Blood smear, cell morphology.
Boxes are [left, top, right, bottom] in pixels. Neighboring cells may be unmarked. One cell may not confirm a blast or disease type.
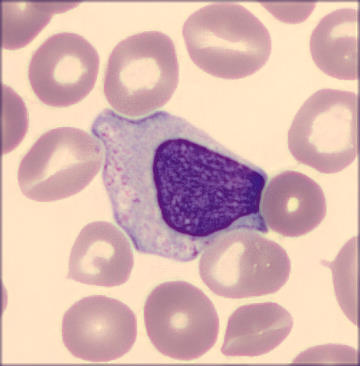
Large granular lymphocyte: [95, 109, 268, 262]